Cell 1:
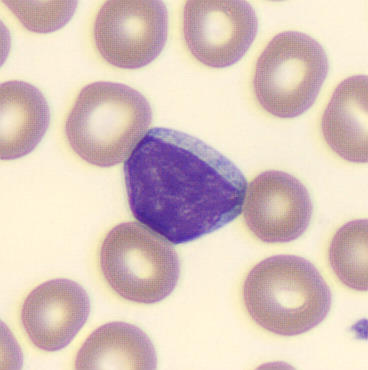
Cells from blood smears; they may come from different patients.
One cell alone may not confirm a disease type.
Chronic lymphocytic leukemia cell.
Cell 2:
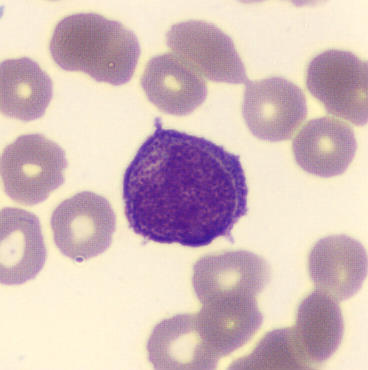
Acute promyelocytic leukemia (AML-M3) cell.
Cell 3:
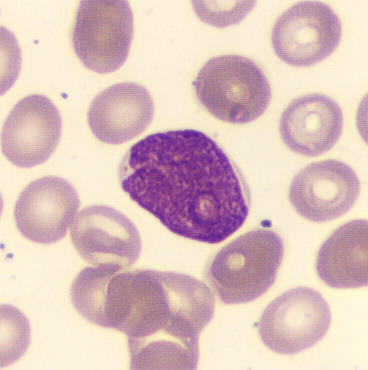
Lymphoblast.
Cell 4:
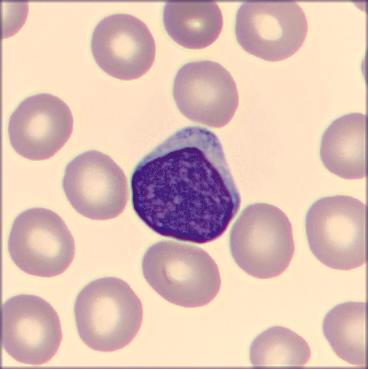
Chronic lymphocytic leukemia cell.
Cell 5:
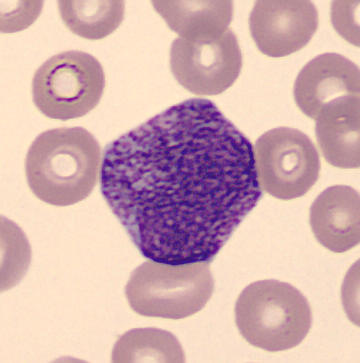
Promyelocyte.
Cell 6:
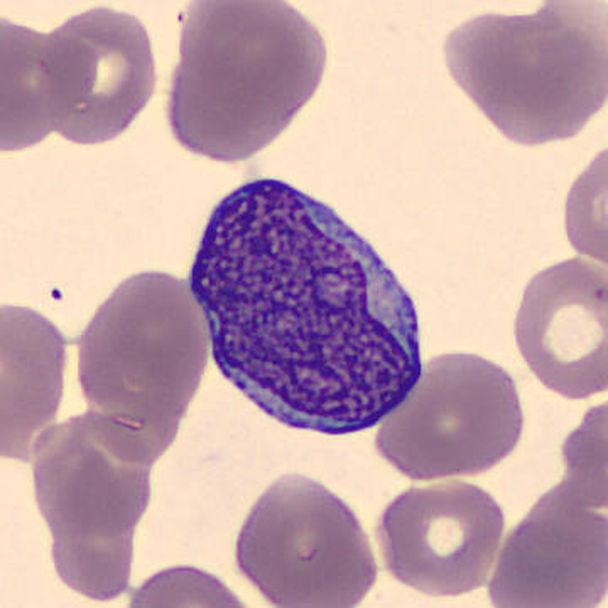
Myeloblast.